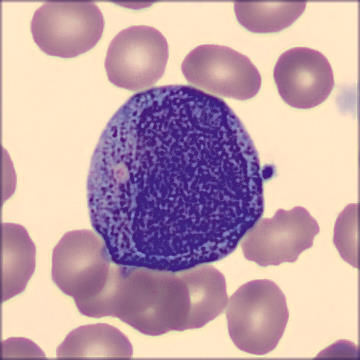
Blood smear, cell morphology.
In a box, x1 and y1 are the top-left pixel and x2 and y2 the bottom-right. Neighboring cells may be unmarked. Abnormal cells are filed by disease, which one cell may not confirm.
x1=85 y1=83 x2=265 y2=275: acute promyelocytic leukemia (AML-M3) cell